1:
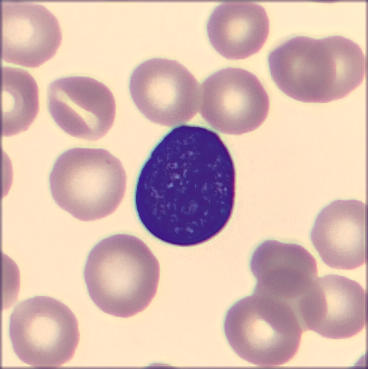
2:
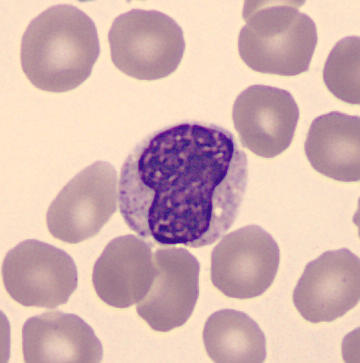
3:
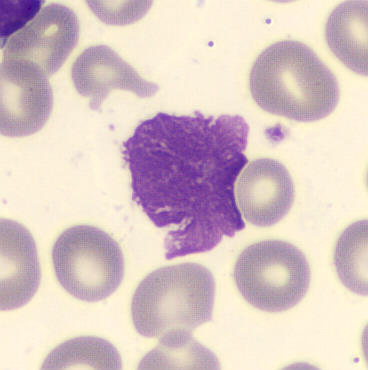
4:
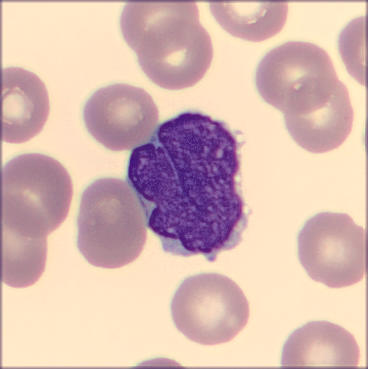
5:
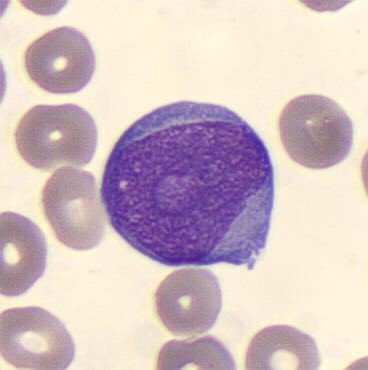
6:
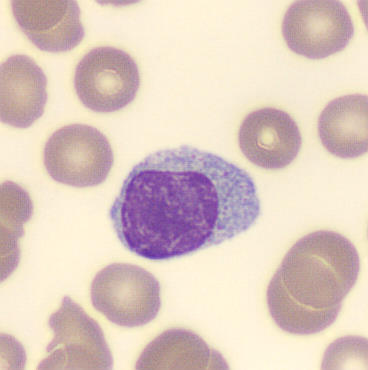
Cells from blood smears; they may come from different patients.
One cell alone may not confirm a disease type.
1: lymphoblast
2: metamyelocyte
3: lysed cell
4: lymphoblast
5: myeloblast
6: large granular lymphocyte